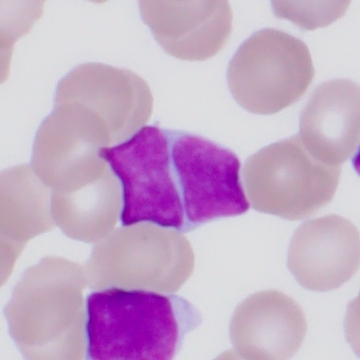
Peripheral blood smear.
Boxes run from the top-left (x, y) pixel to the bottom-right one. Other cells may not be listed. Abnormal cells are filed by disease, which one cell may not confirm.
(58, 254) to (195, 358): follicular lymphoma cell
(104, 123) to (246, 232): follicular lymphoma cell